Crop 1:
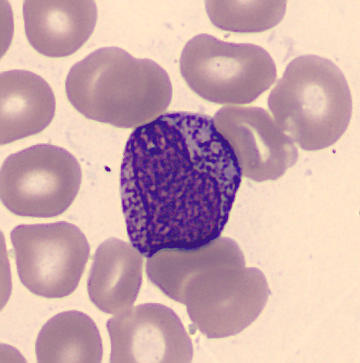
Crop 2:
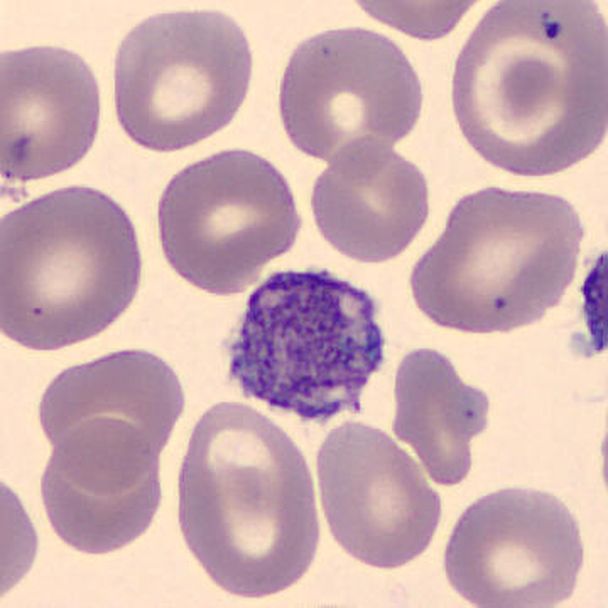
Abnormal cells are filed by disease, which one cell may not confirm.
Separate pictures from peripheral blood smears.
Crop 1: myelocyte
Crop 2: giant platelet